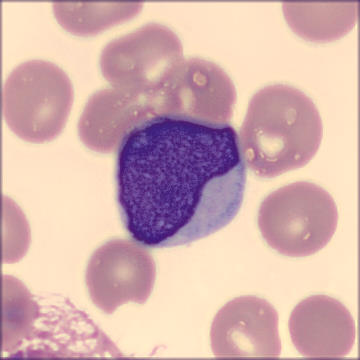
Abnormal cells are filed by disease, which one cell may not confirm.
Blood smear, cell morphology.
Classified as an undifferentiated blast.